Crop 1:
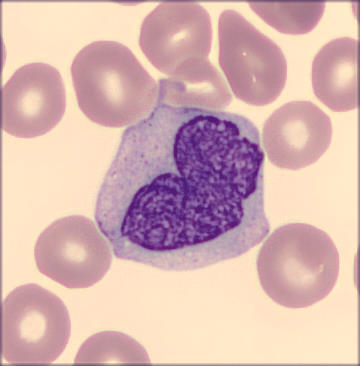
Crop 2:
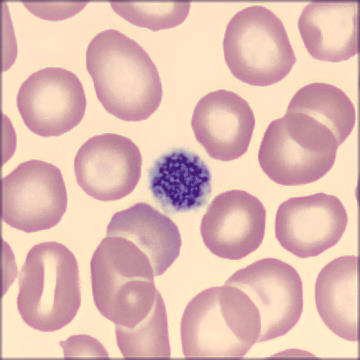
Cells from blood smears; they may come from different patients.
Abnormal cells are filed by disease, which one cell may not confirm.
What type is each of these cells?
Crop 1: monocyte
Crop 2: giant platelet